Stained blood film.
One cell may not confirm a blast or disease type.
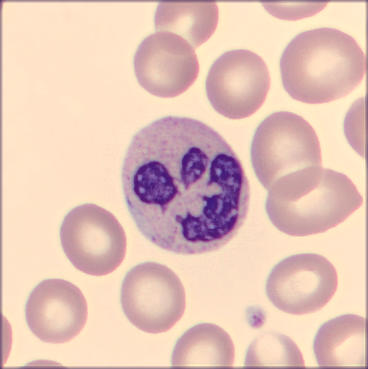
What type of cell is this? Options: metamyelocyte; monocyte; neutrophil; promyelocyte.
This is a neutrophil.